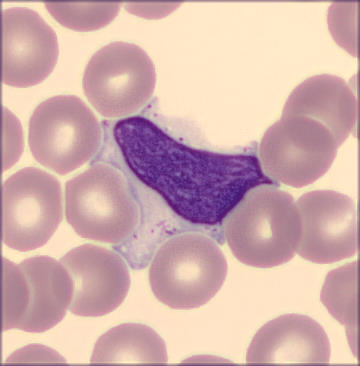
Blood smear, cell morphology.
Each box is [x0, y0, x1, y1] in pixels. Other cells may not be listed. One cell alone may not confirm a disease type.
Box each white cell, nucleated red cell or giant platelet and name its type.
Large granular lymphocyte: [111, 110, 256, 264]